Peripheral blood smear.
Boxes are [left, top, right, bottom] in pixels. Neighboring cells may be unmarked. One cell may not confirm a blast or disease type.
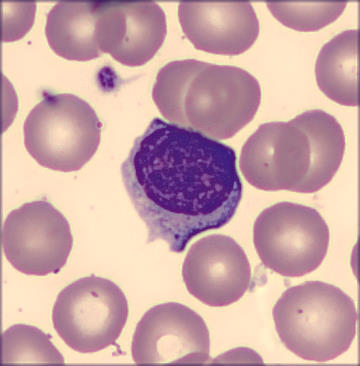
[119, 119, 243, 252]: large granular lymphocyte